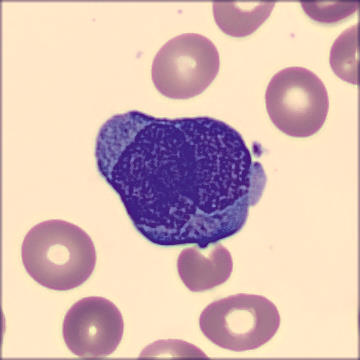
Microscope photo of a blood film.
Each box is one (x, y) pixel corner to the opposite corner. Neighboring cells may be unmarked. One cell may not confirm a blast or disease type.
Acute promyelocytic leukemia (AML-M3) cell: (92, 106) to (260, 249)